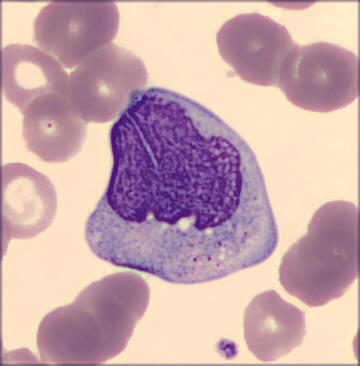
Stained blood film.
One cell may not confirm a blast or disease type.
The cell is a monocyte.